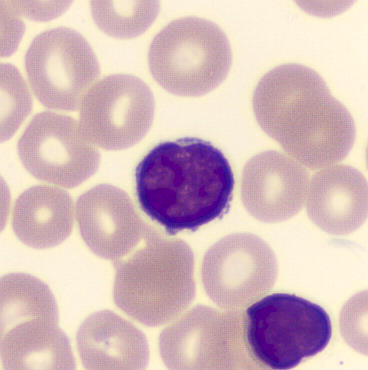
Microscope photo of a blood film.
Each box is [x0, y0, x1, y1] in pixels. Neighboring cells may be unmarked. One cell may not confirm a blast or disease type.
[134, 134, 234, 232]: follicular lymphoma cell
[239, 291, 334, 367]: follicular lymphoma cell